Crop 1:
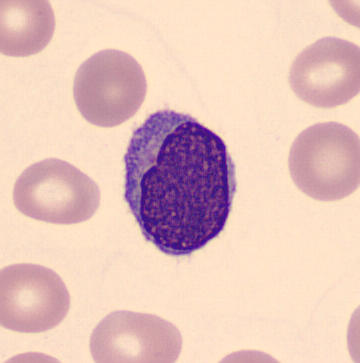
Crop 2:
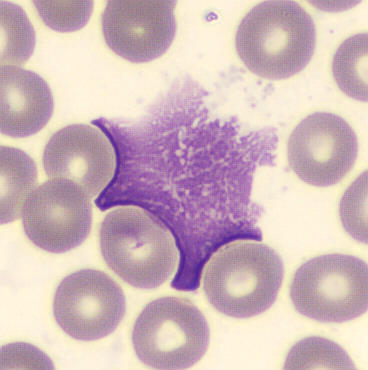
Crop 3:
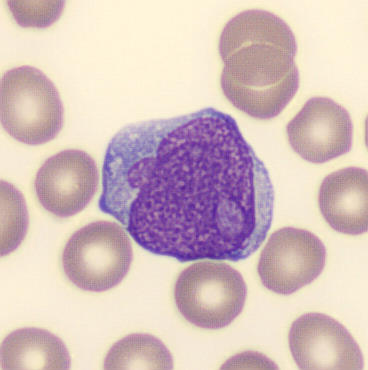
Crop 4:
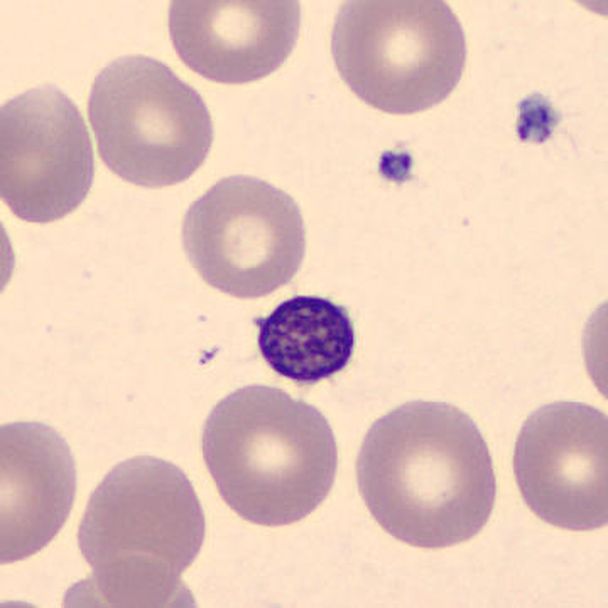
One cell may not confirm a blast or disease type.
Cells from blood smears; they may come from different patients.
Crop 1: marginal zone lymphoma cell
Crop 2: lysed cell
Crop 3: lymphoblast
Crop 4: giant platelet